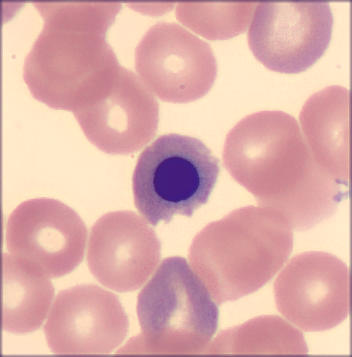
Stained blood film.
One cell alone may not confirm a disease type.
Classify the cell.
Erythroblast.